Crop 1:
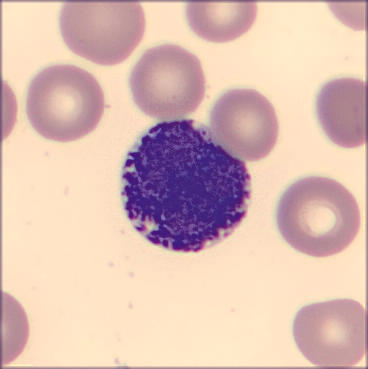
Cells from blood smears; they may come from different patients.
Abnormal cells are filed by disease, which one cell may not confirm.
Basophil.
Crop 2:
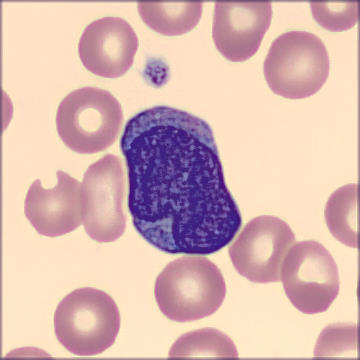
Acute promyelocytic leukemia (AML-M3) cell.
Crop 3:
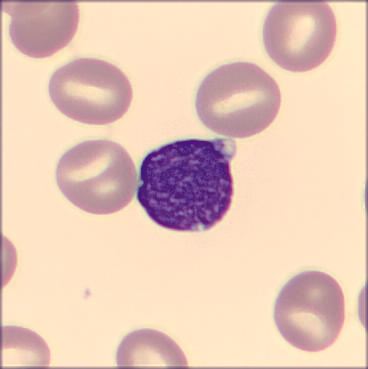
Lymphoblast.